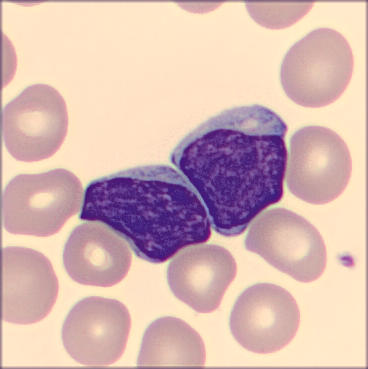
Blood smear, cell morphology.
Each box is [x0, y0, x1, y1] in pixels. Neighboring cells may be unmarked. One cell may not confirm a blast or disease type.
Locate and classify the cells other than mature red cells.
Chronic lymphocytic leukemia cell: [80, 160, 211, 264]
Chronic lymphocytic leukemia cell: [170, 101, 288, 239]